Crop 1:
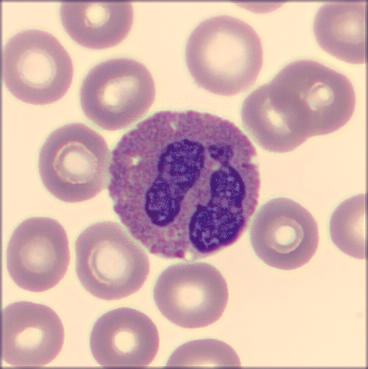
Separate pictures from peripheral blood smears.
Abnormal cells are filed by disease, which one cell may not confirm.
Eosinophil.
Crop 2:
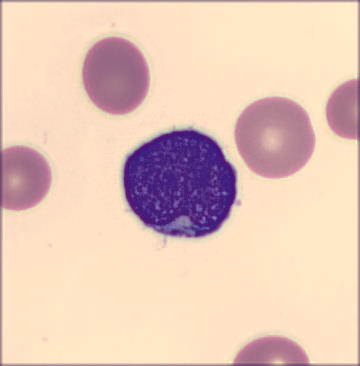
Lymphoblast.
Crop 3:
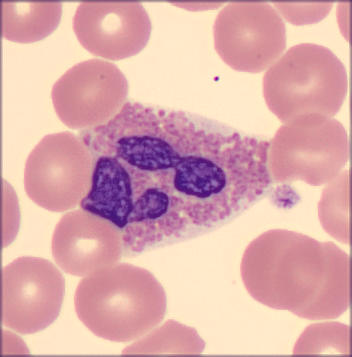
Eosinophil.